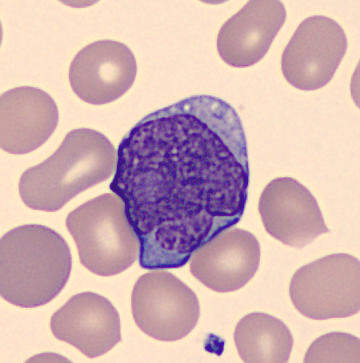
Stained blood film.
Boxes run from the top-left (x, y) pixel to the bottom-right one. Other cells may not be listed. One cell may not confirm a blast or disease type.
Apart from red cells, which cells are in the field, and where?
Lymphoblast: (109, 96) to (251, 269)